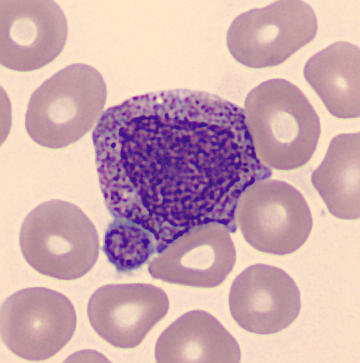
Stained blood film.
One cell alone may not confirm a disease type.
Classified as a promyelocyte.